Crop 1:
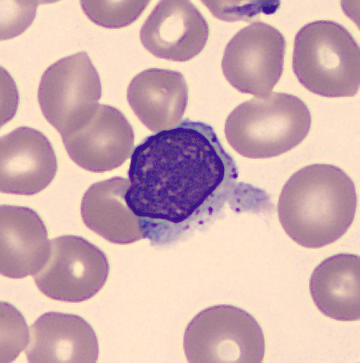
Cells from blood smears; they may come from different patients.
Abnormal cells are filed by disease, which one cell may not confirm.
Large granular lymphocyte.
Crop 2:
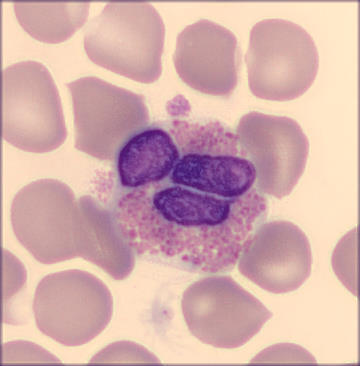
Eosinophil.
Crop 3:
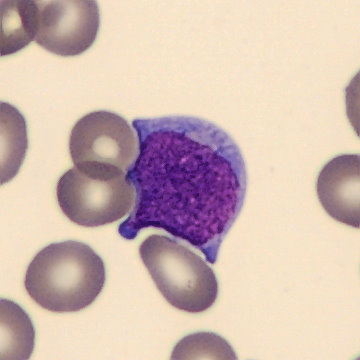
Undifferentiated blast.
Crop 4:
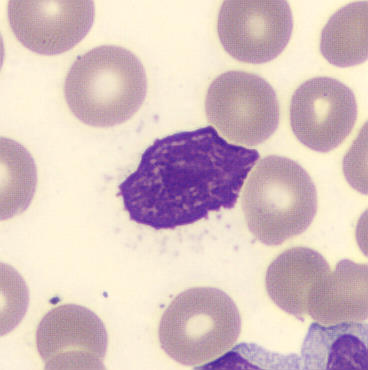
Lysed cell.
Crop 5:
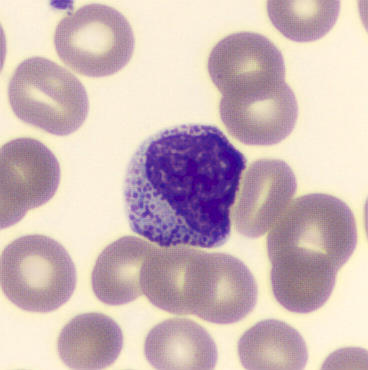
Myelocyte.
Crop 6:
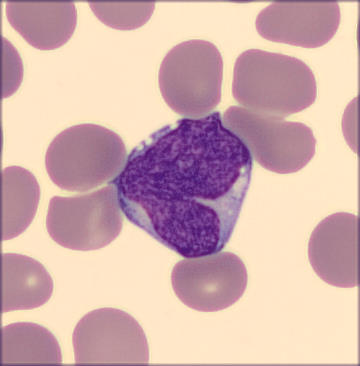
Follicular lymphoma cell.